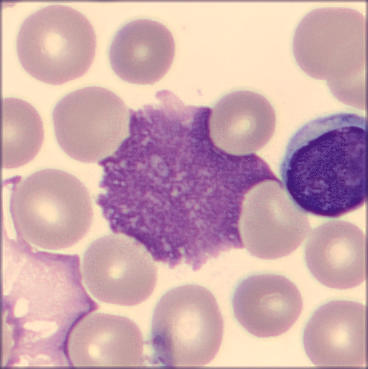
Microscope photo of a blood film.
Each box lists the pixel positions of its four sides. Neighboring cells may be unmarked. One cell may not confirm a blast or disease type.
left=96, top=93, right=256, bottom=271: lysed cell
left=282, top=92, right=364, bottom=222: marginal zone lymphoma cell